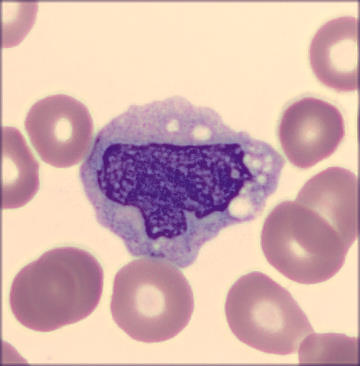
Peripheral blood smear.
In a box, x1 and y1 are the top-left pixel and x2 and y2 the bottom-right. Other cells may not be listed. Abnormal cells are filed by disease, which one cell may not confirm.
Monocyte: x1=77 y1=97 x2=283 y2=269